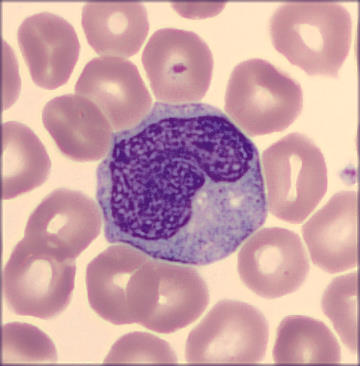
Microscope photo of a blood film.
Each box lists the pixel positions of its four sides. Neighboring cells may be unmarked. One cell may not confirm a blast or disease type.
left=92, top=99, right=270, bottom=267: monocyte